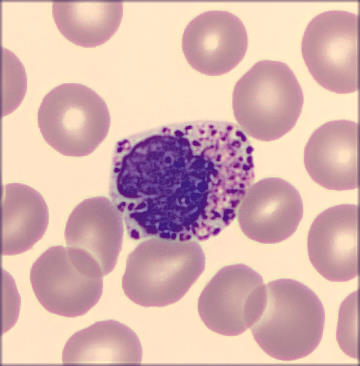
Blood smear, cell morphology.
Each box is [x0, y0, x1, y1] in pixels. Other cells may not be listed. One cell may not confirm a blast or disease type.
Basophil: [109, 117, 254, 242]